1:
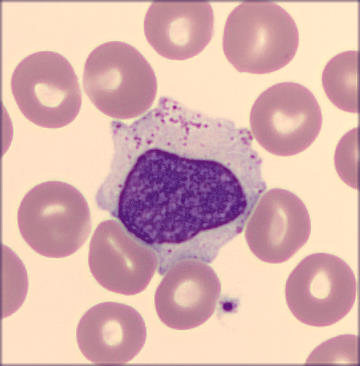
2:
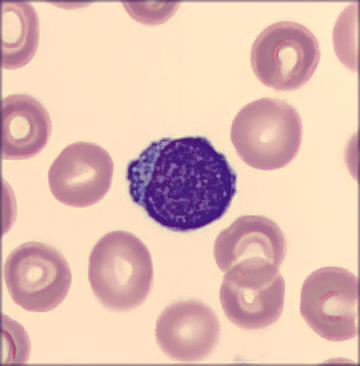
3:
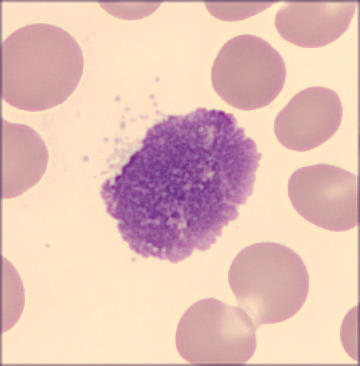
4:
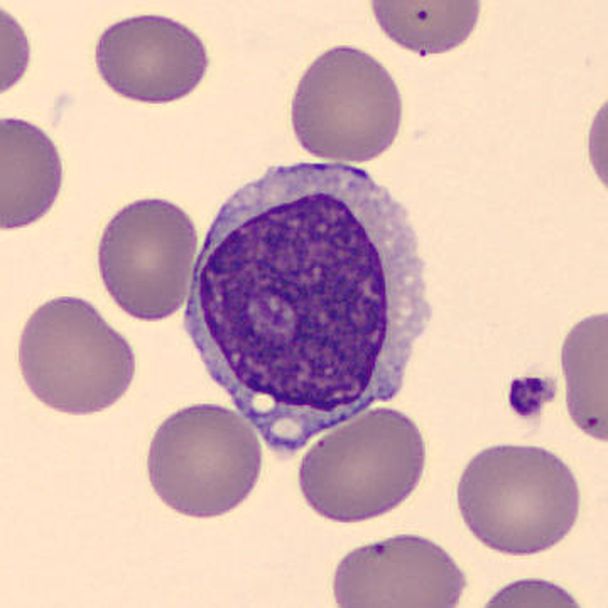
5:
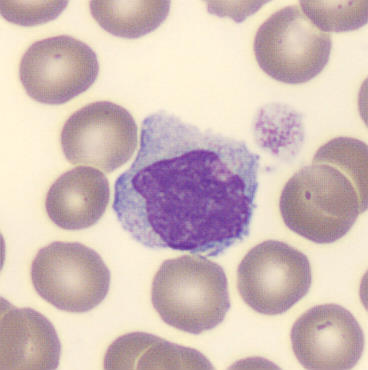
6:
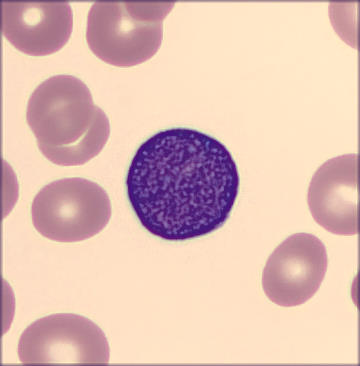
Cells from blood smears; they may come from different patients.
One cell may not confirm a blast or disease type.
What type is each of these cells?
1: large granular lymphocyte
2: lymphocyte
3: lysed cell
4: marginal zone lymphoma cell
5: large granular lymphocyte
6: lymphoblast